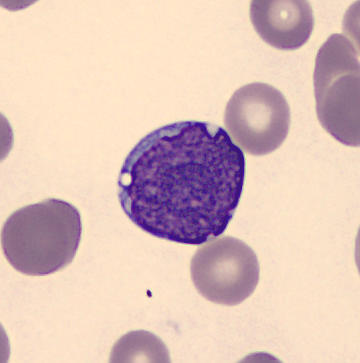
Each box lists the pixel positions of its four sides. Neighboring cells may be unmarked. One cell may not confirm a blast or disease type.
Peripheral blood smear.
Lymphoblast: left=116, top=118, right=248, bottom=246